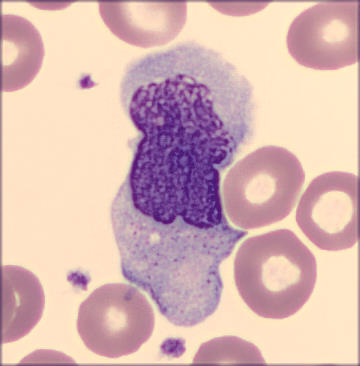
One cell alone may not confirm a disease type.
Blood smear, cell morphology.
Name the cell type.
Monocyte.